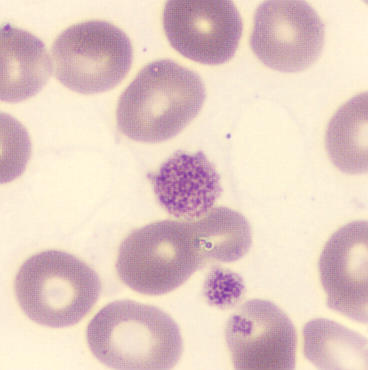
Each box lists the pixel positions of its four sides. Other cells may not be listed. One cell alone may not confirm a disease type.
Blood smear, cell morphology.
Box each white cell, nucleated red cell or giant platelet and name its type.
Giant platelet: left=136, top=142, right=235, bottom=217